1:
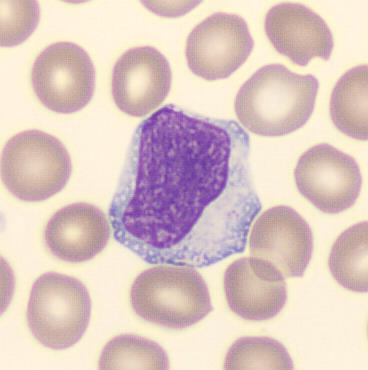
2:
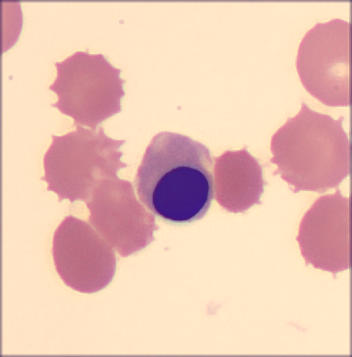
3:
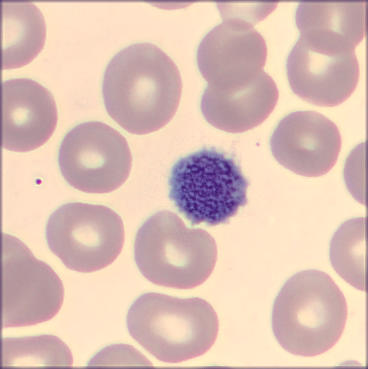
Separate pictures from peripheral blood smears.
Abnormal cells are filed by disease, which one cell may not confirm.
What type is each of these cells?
1: hyperbasophilic/activated lymphocyte
2: erythroblast
3: giant platelet